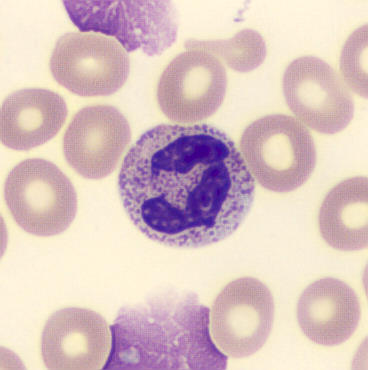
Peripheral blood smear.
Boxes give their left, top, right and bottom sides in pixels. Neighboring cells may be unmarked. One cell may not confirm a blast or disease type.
Lysed cell: left=64, top=284, right=238, bottom=370
Neutrophil: left=116, top=120, right=257, bottom=252